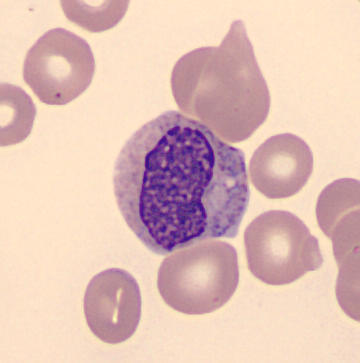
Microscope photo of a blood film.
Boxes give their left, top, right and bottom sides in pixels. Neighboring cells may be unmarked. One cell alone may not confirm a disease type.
left=110, top=110, right=249, bottom=256: metamyelocyte